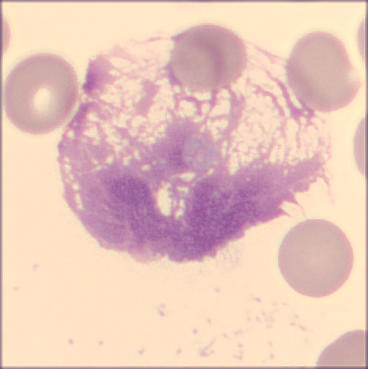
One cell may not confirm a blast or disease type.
Stained blood film.
The cell is a lysed cell.